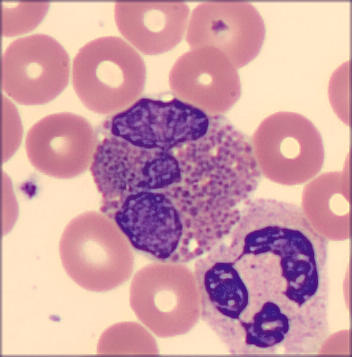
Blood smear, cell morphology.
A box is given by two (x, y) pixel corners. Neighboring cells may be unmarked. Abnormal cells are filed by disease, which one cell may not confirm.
Eosinophil: (90, 94)-(258, 265)